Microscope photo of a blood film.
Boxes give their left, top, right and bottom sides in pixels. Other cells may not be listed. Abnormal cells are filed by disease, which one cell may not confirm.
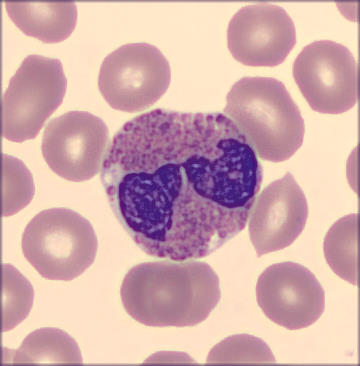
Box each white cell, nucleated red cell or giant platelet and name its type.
Eosinophil: left=100, top=107, right=263, bottom=262